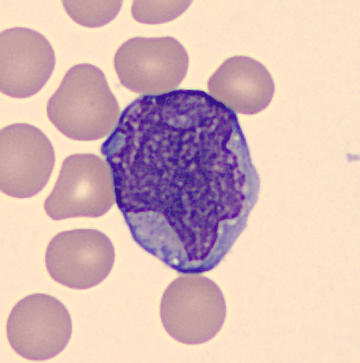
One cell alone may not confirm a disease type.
Microscope photo of a blood film.
Lymphoblast.